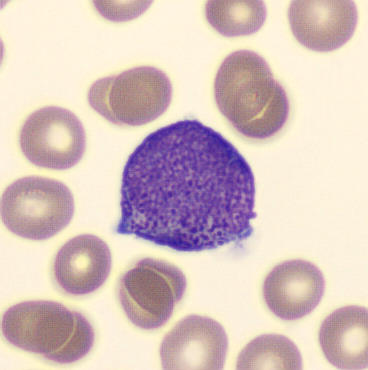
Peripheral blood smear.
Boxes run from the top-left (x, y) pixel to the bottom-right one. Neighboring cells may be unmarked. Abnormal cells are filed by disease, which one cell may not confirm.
(110, 116) to (261, 258): acute promyelocytic leukemia (AML-M3) cell